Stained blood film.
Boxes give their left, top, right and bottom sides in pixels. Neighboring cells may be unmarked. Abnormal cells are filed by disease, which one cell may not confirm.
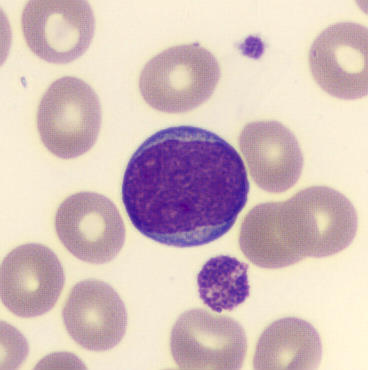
left=119, top=123, right=251, bottom=250: myeloblast